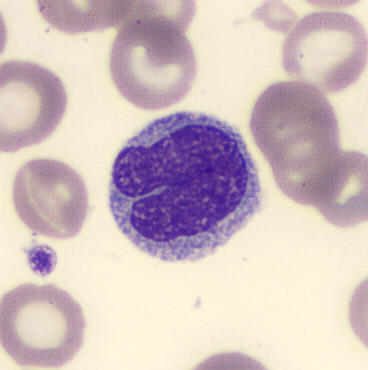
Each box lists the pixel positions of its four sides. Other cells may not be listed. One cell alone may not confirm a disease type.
Microscope photo of a blood film.
left=106, top=108, right=264, bottom=265: monocyte